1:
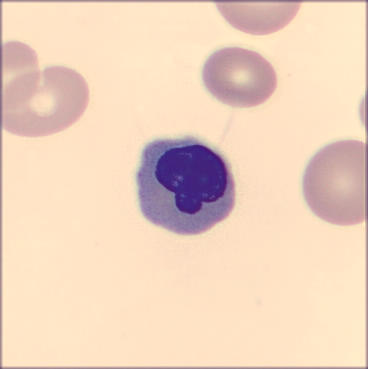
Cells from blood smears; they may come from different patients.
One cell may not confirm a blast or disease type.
Erythroblast.
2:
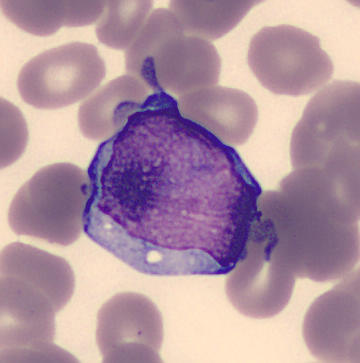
Undifferentiated blast.
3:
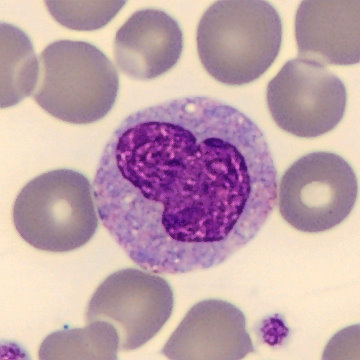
Monocyte.
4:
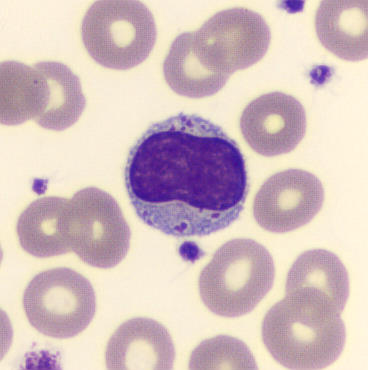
Large granular lymphocyte.